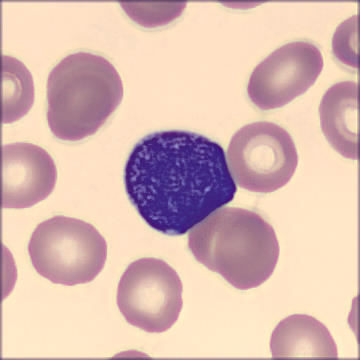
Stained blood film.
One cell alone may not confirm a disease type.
The cell is an undifferentiated blast.